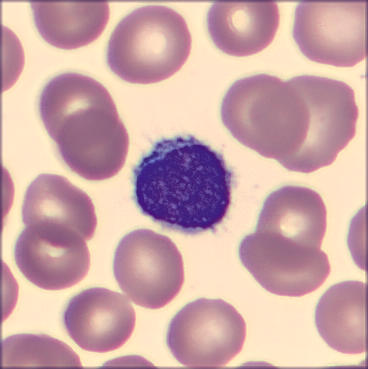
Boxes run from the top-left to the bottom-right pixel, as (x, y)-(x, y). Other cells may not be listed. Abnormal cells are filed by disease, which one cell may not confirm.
Blood smear, cell morphology.
Lymphocyte: (130, 132)-(234, 236)